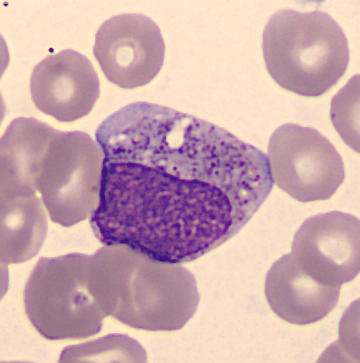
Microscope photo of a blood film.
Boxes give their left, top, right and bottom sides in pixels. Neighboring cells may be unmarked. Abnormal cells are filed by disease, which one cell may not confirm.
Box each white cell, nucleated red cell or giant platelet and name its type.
Myelocyte: left=87, top=100, right=268, bottom=266